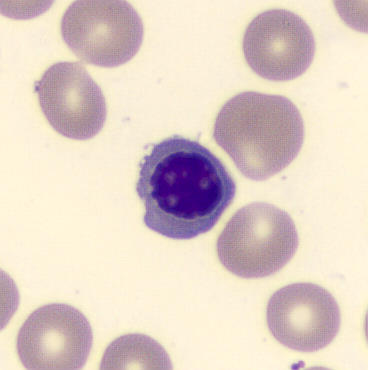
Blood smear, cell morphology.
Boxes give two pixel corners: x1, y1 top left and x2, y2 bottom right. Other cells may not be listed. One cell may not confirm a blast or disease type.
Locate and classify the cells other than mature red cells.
Erythroblast: x1=134 y1=134 x2=236 y2=240